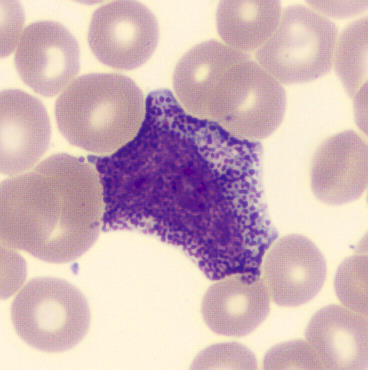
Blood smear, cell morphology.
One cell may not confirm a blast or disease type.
Promyelocyte.